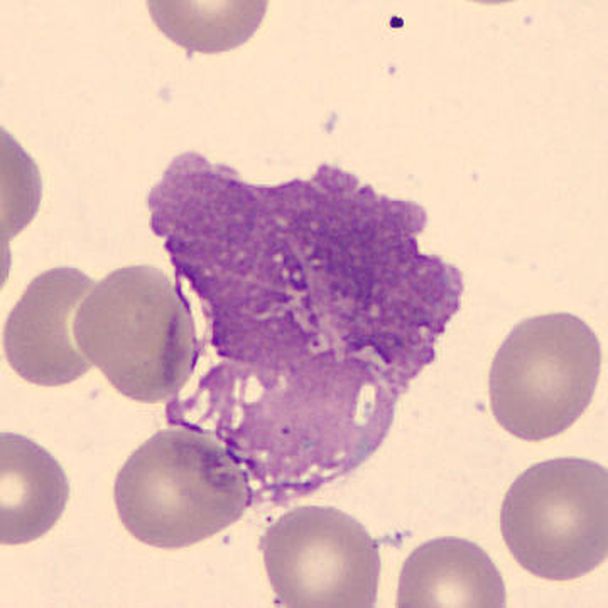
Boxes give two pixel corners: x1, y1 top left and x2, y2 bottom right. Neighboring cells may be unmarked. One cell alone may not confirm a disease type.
Stained blood film.
x1=148 y1=158 x2=456 y2=503: lysed cell